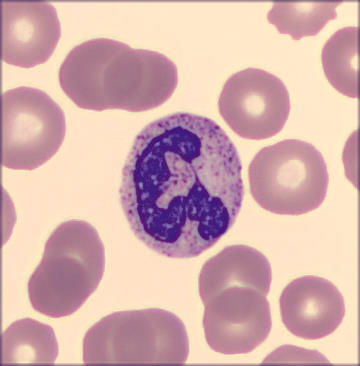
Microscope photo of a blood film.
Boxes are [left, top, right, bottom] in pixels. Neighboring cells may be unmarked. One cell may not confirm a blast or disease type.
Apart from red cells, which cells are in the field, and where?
Neutrophil: [119, 111, 246, 260]